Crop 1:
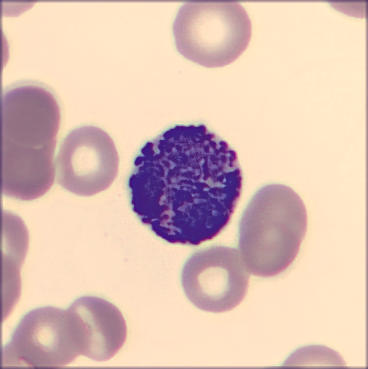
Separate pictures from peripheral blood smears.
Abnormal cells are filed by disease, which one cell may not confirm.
Basophil.
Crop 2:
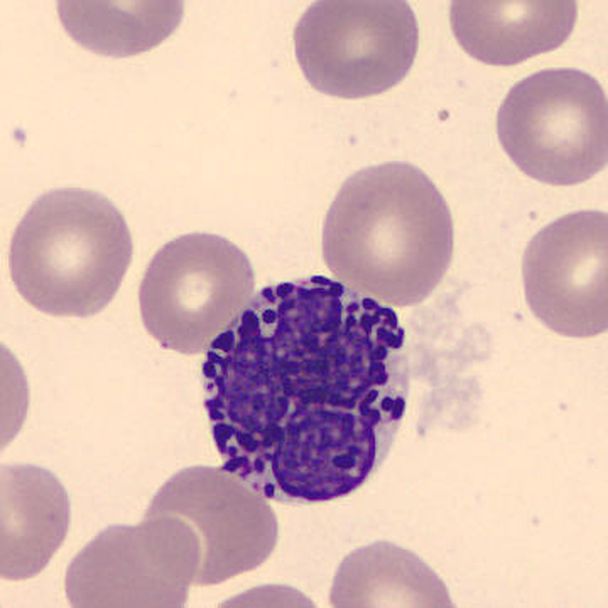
Basophil.
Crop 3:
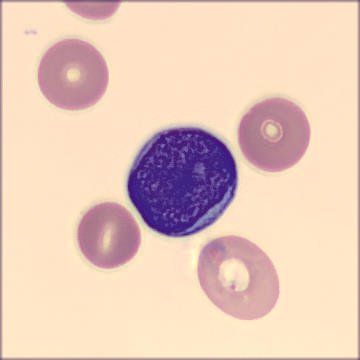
Lymphoblast.
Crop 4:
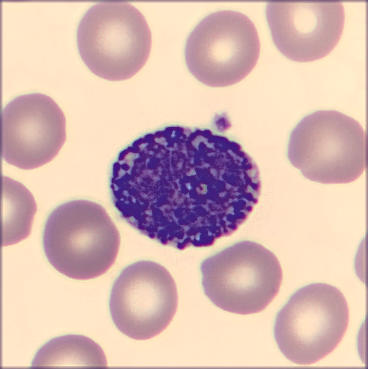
Basophil.
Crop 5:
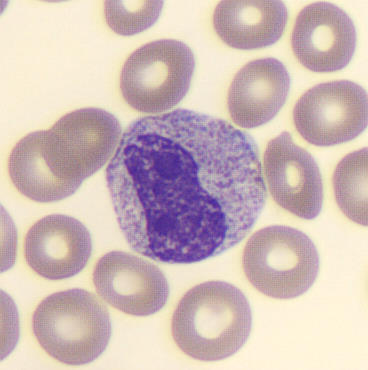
Metamyelocyte.
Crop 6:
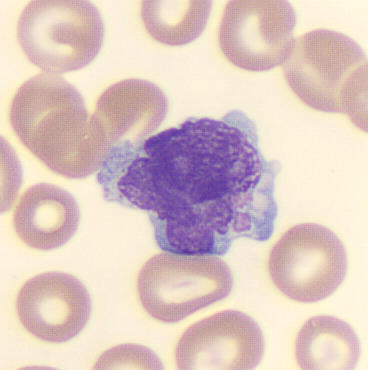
Lymphoblast.